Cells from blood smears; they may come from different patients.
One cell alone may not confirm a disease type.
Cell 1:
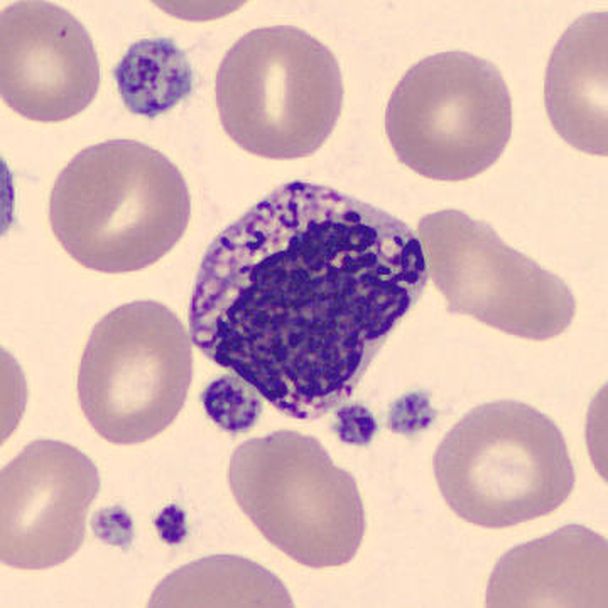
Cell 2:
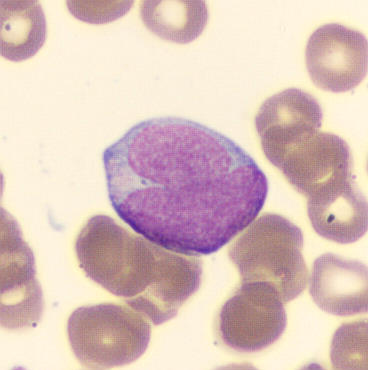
Cell 1: basophil
Cell 2: acute promyelocytic leukemia (AML-M3) cell